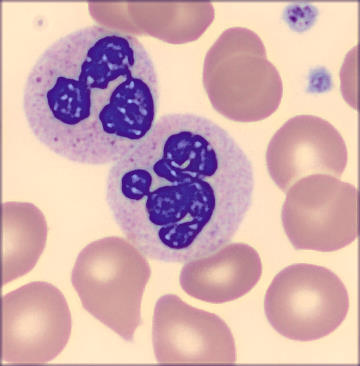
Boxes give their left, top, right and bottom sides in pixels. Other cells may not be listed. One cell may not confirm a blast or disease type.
Stained blood film.
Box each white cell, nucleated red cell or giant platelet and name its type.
Neutrophil: left=21, top=25, right=161, bottom=168
Neutrophil: left=104, top=113, right=254, bottom=266